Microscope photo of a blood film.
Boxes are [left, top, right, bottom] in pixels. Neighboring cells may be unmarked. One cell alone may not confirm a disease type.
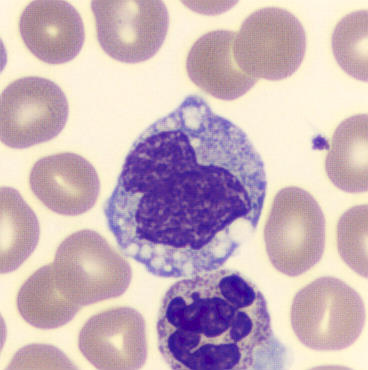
[102, 93, 270, 280]: monocyte